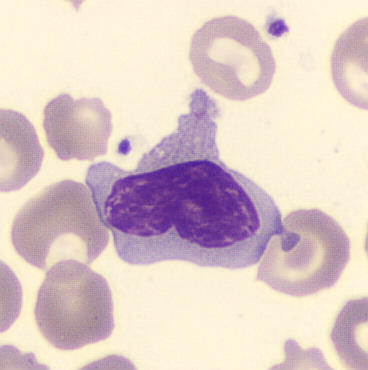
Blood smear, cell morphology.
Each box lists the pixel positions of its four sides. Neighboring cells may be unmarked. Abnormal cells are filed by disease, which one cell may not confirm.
Hyperbasophilic/activated lymphocyte: left=61, top=83, right=239, bottom=264